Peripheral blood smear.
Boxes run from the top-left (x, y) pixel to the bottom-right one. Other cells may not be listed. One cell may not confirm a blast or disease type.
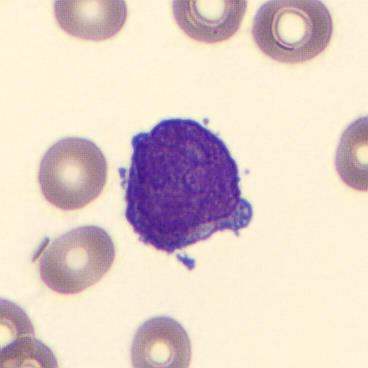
Acute promyelocytic leukemia (AML-M3) cell: (117, 115) to (252, 255)